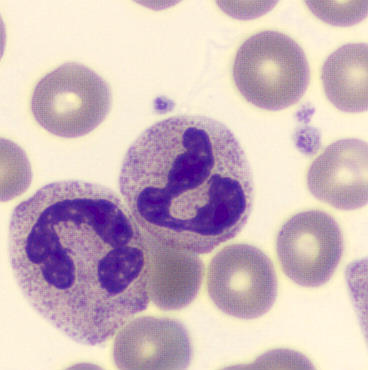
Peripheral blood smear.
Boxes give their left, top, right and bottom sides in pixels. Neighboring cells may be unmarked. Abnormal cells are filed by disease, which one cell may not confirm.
Neutrophil: left=116, top=114, right=256, bottom=260